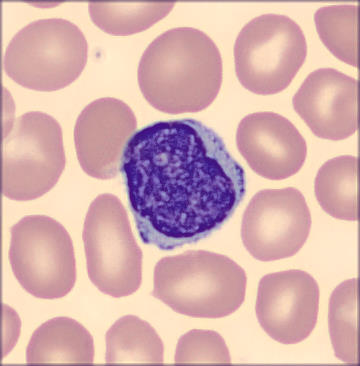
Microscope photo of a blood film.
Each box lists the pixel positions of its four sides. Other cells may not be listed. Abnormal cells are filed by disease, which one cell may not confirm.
left=120, top=117, right=246, bottom=252: chronic lymphocytic leukemia cell